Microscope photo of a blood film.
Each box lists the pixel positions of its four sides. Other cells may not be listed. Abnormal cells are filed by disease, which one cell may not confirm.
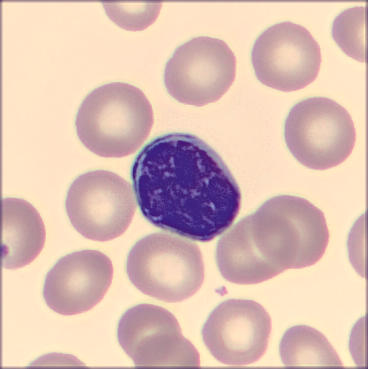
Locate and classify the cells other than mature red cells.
Chronic lymphocytic leukemia cell: left=129, top=129, right=241, bottom=241